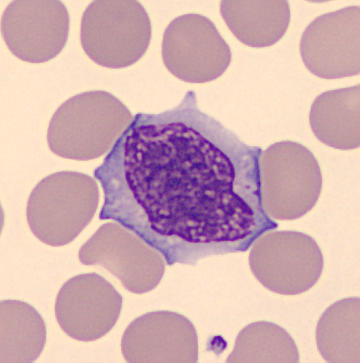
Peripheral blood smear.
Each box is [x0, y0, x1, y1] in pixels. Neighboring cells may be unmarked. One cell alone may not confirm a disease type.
Hyperbasophilic/activated lymphocyte: [93, 97, 272, 266]